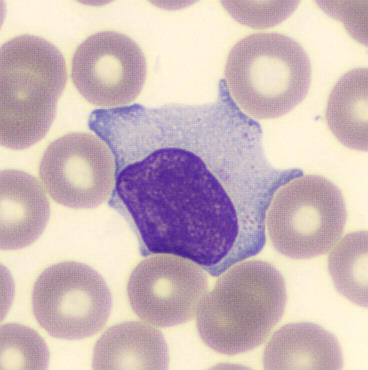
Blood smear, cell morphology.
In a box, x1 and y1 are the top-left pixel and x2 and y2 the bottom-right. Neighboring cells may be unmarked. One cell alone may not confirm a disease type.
x1=86 y1=97 x2=278 y2=279: hyperbasophilic/activated lymphocyte